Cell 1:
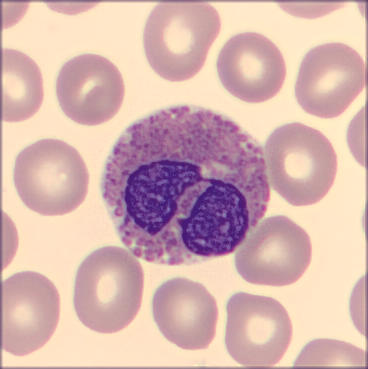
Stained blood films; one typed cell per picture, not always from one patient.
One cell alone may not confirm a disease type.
Eosinophil.
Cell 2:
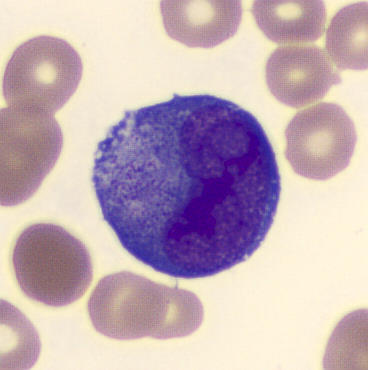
Monoblast.